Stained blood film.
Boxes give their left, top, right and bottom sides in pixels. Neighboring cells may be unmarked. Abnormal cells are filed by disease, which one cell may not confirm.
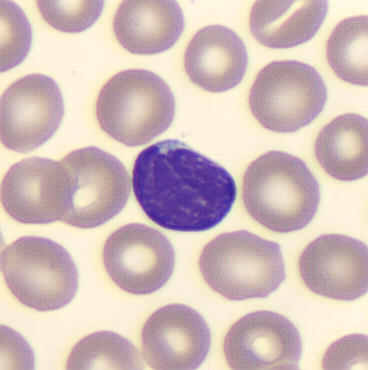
Follicular lymphoma cell: left=130, top=135, right=238, bottom=233